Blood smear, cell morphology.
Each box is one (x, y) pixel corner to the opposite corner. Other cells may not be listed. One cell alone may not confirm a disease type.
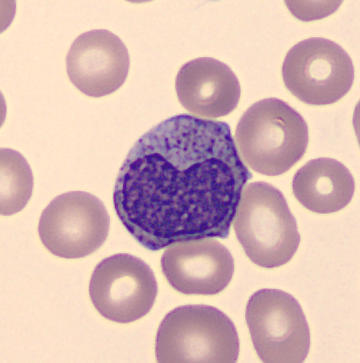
Metamyelocyte: (110, 113) to (250, 254)